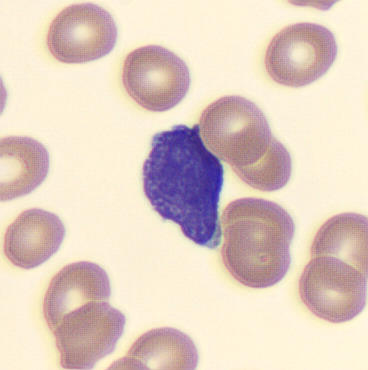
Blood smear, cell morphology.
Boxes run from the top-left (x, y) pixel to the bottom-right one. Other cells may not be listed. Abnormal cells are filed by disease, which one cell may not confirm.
Lymphoblast: (138, 120) to (225, 249)